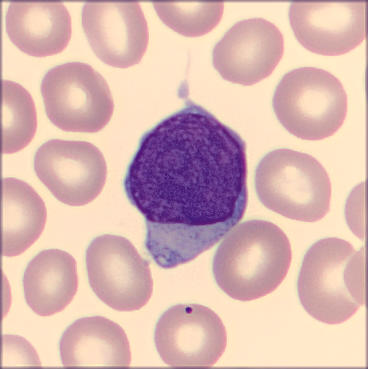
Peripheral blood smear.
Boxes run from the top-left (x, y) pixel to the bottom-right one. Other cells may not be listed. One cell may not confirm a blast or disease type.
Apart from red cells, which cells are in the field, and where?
Sézary cell: (122, 103) to (250, 268)